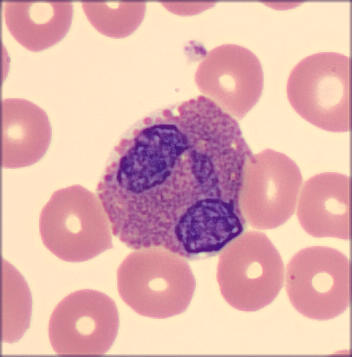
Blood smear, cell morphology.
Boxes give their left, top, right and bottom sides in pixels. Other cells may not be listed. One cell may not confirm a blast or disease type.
Eosinophil: left=97, top=98, right=251, bottom=262